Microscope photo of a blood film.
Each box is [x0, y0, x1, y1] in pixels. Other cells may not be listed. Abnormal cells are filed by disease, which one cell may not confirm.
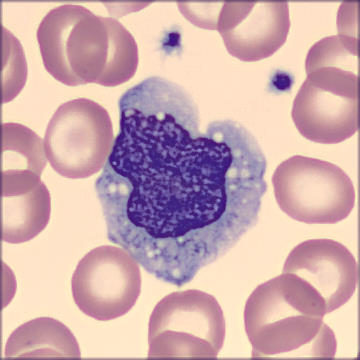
Monocyte: [92, 77, 263, 291]